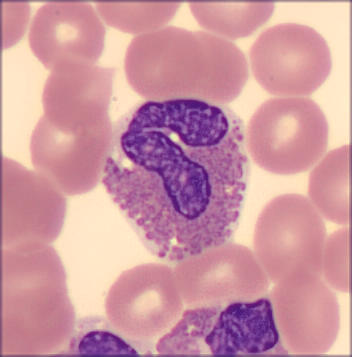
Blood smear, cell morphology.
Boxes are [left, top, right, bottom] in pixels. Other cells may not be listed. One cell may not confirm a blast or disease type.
Eosinophil: [25, 317, 163, 357]
Eosinophil: [102, 97, 250, 261]
Eosinophil: [153, 297, 296, 355]
3 cells are marked: eosinophil (3).